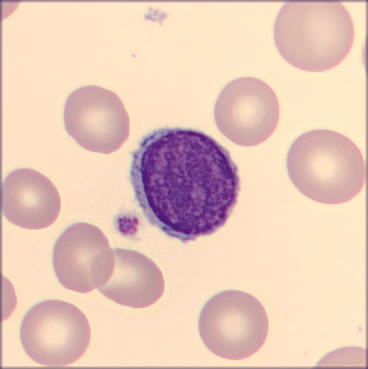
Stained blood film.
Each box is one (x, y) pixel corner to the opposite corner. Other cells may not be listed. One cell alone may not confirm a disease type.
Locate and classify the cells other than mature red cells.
Marginal zone lymphoma cell: (129, 124) to (240, 242)